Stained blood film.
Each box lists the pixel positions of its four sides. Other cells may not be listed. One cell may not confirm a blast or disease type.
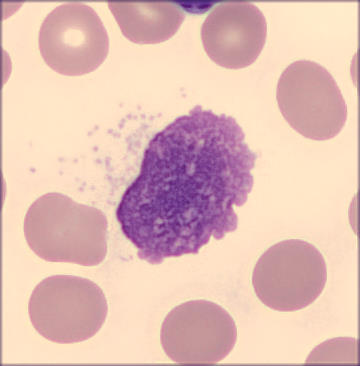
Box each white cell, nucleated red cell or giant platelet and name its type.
Lysed cell: left=114, top=107, right=255, bottom=264